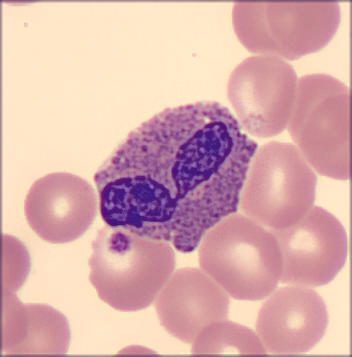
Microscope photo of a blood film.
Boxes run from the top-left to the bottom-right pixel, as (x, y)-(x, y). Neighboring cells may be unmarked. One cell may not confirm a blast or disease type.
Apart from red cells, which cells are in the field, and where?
Eosinophil: (93, 99)-(256, 250)